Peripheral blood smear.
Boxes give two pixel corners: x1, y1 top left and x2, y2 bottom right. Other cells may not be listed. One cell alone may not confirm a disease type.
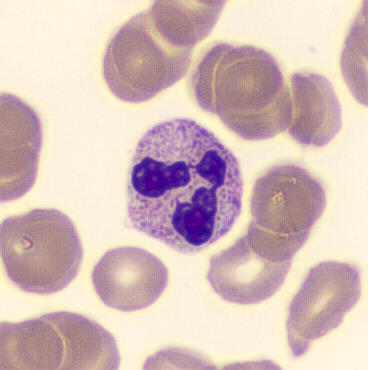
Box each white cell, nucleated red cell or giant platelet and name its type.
Neutrophil: x1=123 y1=117 x2=247 y2=257